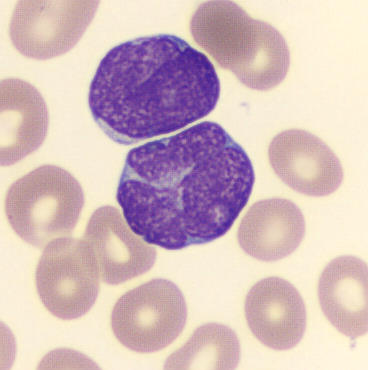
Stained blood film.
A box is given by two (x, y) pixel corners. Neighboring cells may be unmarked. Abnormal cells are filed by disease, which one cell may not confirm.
(86, 30)-(222, 145): mantle cell lymphoma cell
(115, 120)-(258, 251): mantle cell lymphoma cell